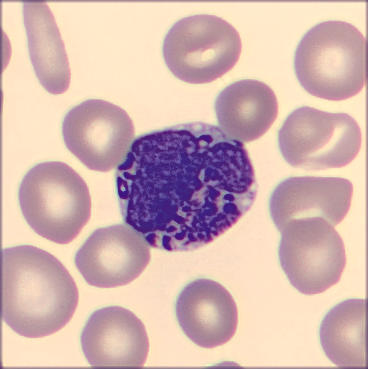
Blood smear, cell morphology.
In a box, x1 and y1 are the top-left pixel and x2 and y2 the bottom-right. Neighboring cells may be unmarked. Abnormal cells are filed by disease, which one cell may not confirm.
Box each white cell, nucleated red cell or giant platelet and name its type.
Basophil: x1=113 y1=118 x2=259 y2=254